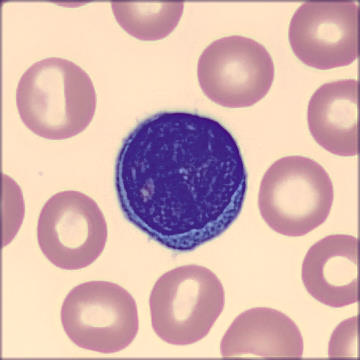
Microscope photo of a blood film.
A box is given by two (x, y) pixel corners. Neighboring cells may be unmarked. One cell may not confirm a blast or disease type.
Sézary cell: (113, 107)-(249, 253)